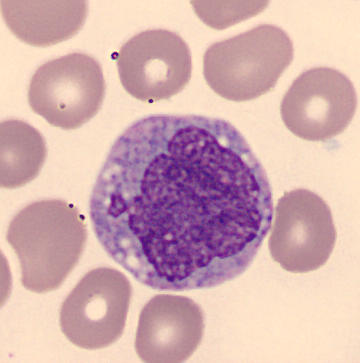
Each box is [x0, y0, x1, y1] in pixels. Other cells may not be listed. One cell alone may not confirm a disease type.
Peripheral blood smear.
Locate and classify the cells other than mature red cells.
Monoblast: [87, 111, 271, 291]